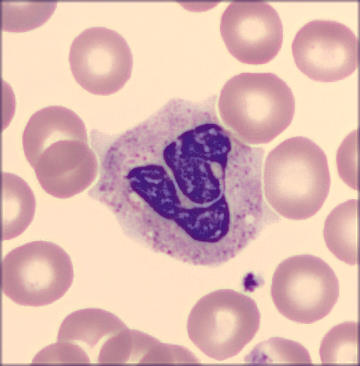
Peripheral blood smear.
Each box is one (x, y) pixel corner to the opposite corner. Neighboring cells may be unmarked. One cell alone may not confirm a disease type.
Neutrophil: (96, 98) to (265, 268)